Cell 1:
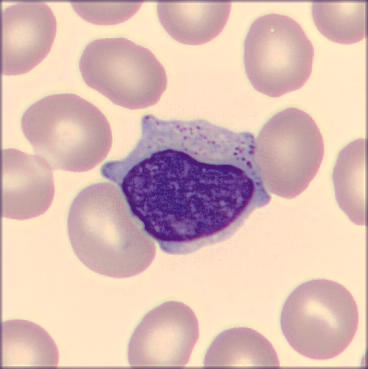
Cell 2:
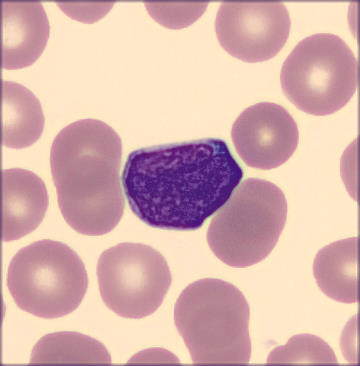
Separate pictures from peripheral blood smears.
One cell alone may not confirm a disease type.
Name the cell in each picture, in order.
Cell 1: large granular lymphocyte
Cell 2: follicular lymphoma cell